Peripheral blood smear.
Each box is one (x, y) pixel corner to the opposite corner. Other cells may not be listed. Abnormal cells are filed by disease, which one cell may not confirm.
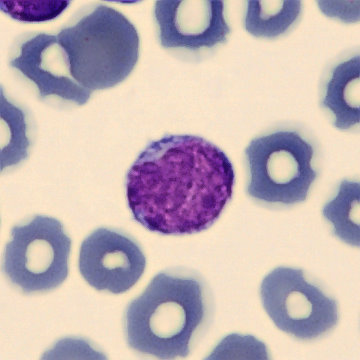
(0, 0) to (88, 24): chronic lymphocytic leukemia cell
(124, 131) to (237, 237): chronic lymphocytic leukemia cell